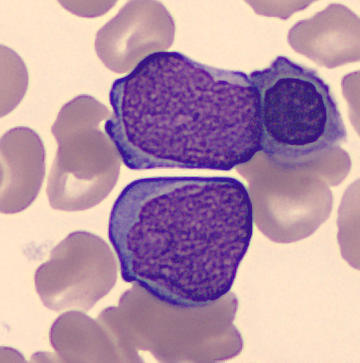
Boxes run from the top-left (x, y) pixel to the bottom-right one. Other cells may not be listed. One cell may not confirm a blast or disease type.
Blood smear, cell morphology.
(104, 50) to (262, 174): myeloblast
(107, 174) to (253, 307): myeloblast
(267, 78) to (338, 158): erythroblast
3 cells are marked: myeloblast (2) and erythroblast (1).